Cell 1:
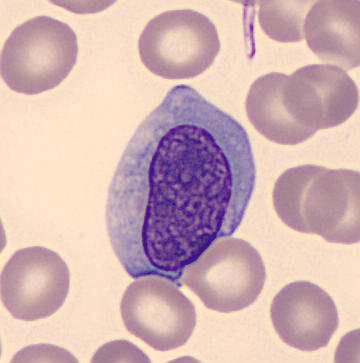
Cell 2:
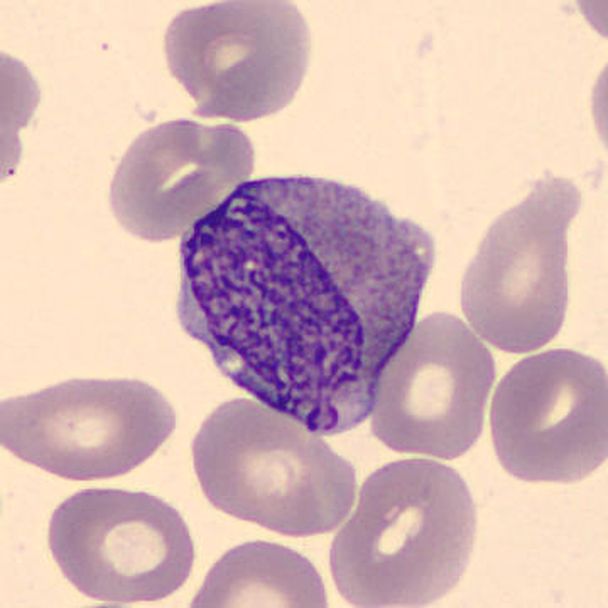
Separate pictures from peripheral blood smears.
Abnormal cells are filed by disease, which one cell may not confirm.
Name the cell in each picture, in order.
Cell 1: hyperbasophilic/activated lymphocyte
Cell 2: myelocyte